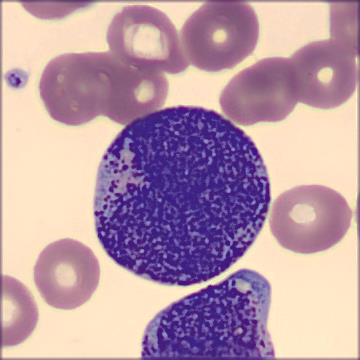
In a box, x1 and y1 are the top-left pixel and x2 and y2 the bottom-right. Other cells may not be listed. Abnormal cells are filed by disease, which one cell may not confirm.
Blood smear, cell morphology.
Acute promyelocytic leukemia (AML-M3) cell: x1=91 y1=103 x2=272 y2=288
Acute promyelocytic leukemia (AML-M3) cell: x1=112 y1=296 x2=304 y2=360